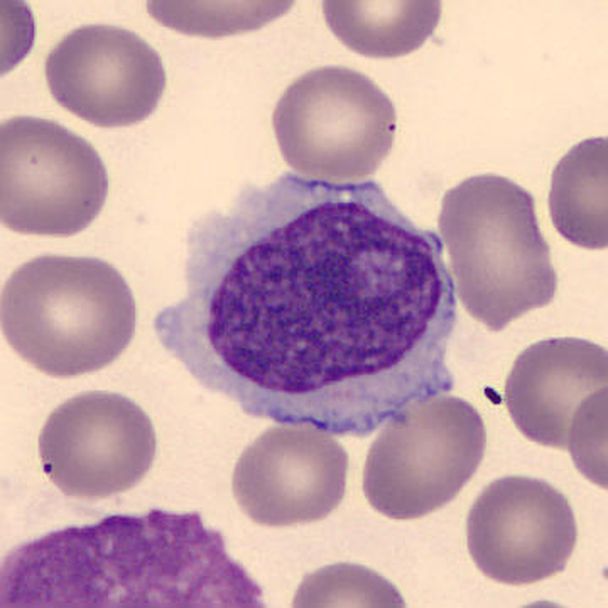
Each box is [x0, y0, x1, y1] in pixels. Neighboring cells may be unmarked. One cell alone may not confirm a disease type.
Stained blood film.
[156, 170, 462, 439]: marginal zone lymphoma cell